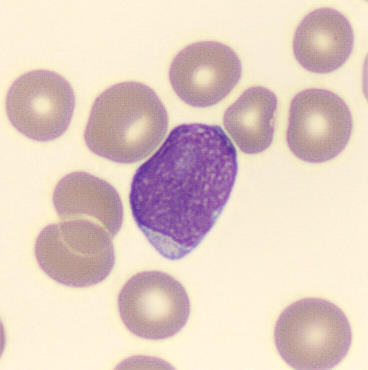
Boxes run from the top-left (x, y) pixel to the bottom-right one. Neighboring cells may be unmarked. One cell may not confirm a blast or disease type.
Stained blood film.
(127, 119) to (241, 262): undifferentiated blast